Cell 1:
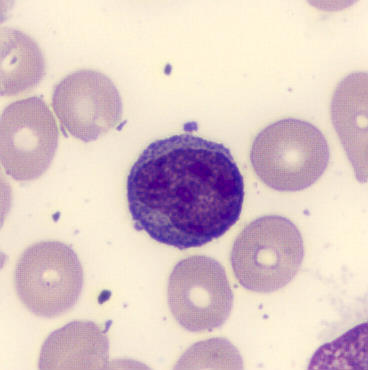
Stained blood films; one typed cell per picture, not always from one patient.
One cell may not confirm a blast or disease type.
Lymphoblast.
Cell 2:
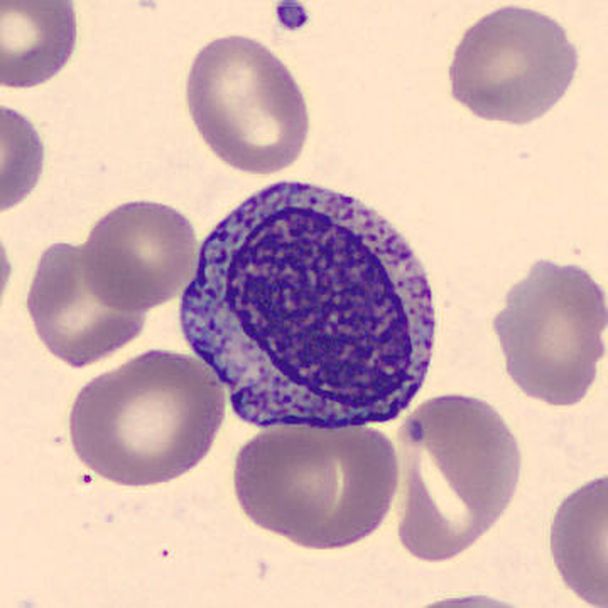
Myelocyte.
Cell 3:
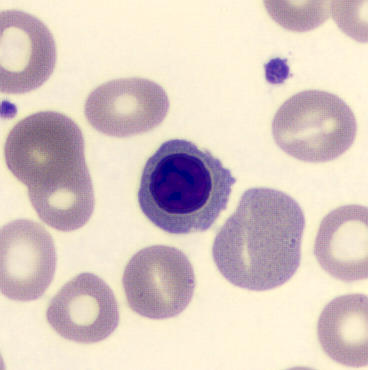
Erythroblast.
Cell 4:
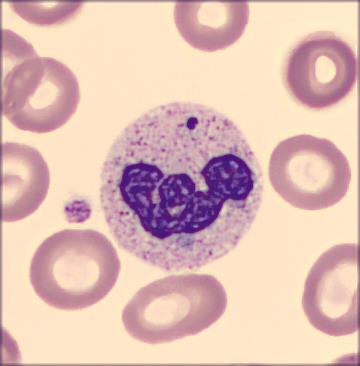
Neutrophil.
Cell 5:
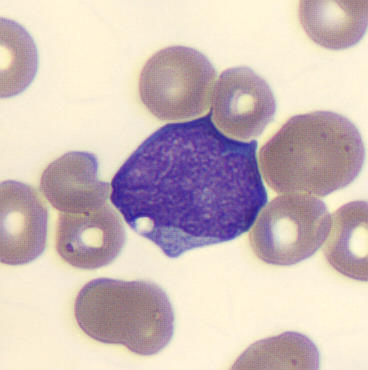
Myeloblast.
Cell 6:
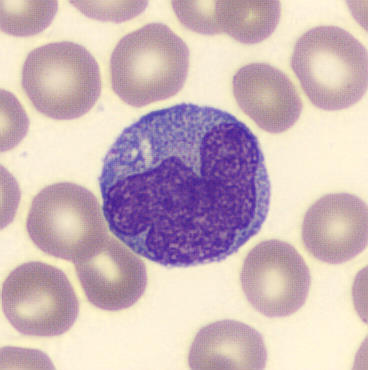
Monocyte.